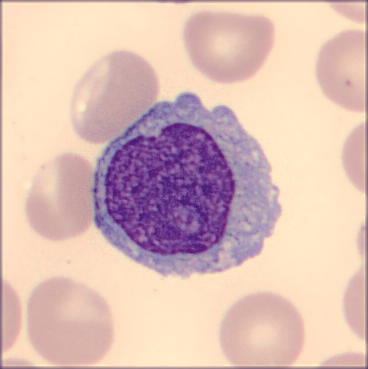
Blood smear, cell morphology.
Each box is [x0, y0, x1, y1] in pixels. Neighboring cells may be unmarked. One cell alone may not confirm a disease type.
Marginal zone lymphoma cell: [88, 90, 281, 280]